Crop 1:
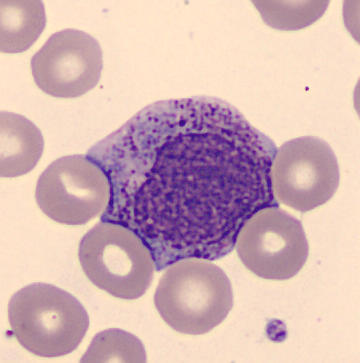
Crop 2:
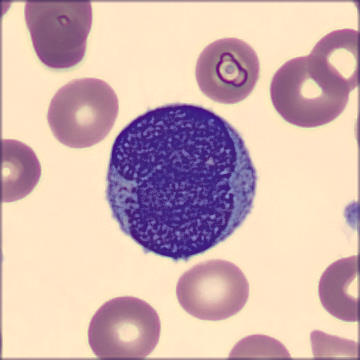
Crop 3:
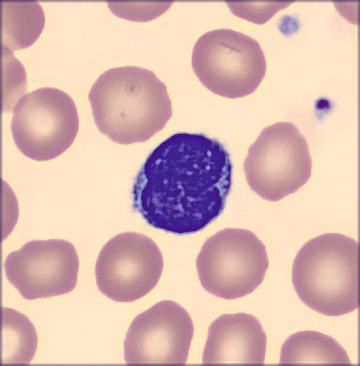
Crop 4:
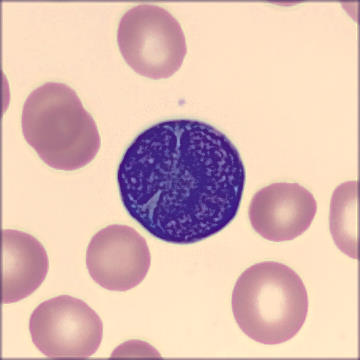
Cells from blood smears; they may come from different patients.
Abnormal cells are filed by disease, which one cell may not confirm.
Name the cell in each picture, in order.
Crop 1: promyelocyte
Crop 2: acute promyelocytic leukemia (AML-M3) cell
Crop 3: follicular lymphoma cell
Crop 4: acute promyelocytic leukemia (AML-M3) cell